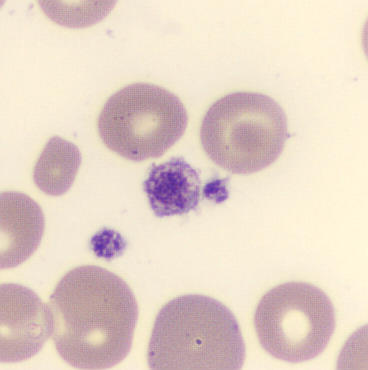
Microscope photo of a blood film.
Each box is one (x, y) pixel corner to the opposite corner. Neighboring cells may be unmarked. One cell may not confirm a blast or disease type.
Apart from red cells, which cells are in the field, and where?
Giant platelet: (139, 135) to (195, 224)